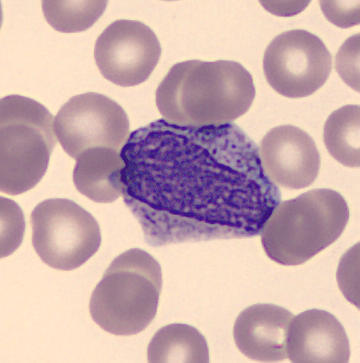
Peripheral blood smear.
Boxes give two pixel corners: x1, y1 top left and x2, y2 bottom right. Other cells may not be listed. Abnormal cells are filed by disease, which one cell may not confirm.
x1=117 y1=114 x2=277 y2=249: myelocyte